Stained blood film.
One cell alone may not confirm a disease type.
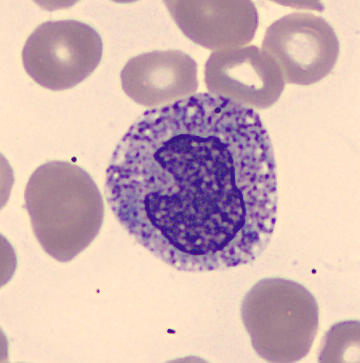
Metamyelocyte.